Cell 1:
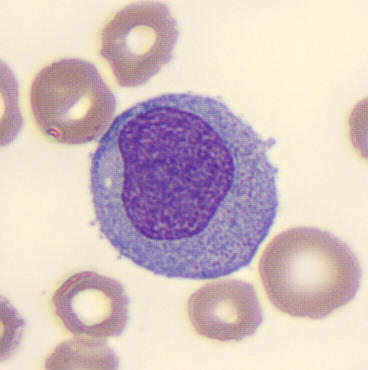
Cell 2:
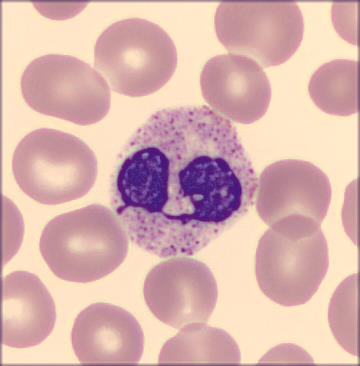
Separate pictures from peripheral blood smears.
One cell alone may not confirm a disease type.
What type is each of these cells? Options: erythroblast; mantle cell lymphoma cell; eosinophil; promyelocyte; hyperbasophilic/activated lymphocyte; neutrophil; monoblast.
Cell 1: monoblast
Cell 2: neutrophil